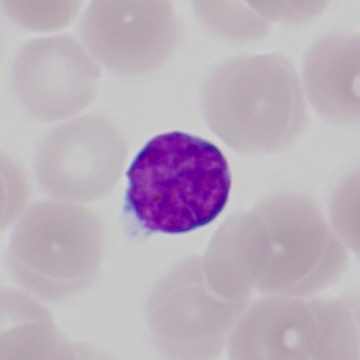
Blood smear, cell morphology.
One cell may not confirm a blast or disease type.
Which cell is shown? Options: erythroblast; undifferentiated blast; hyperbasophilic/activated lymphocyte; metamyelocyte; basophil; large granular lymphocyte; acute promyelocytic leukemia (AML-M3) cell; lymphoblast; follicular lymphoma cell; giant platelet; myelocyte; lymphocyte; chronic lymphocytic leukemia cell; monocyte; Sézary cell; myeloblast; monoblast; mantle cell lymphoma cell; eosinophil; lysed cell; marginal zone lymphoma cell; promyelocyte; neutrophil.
Follicular lymphoma cell.